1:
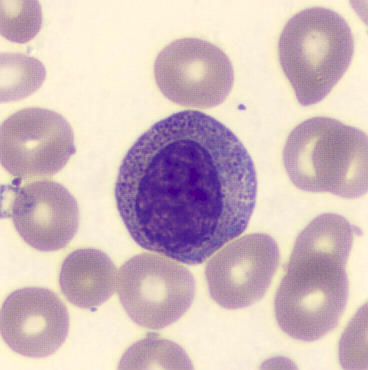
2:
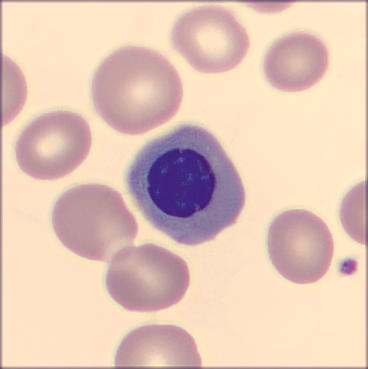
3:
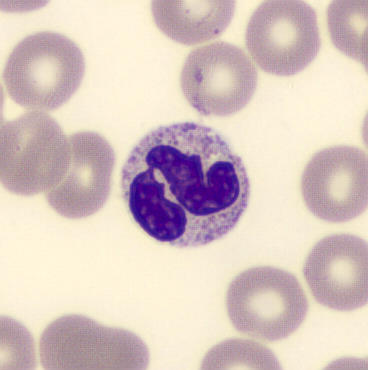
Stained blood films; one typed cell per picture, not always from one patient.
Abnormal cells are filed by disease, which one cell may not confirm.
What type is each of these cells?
1: myelocyte
2: erythroblast
3: neutrophil